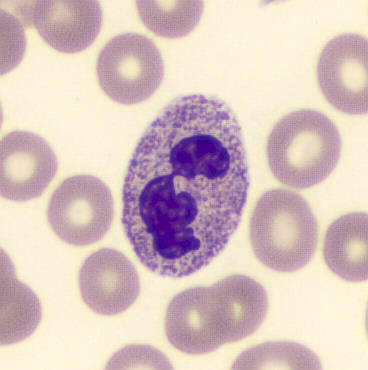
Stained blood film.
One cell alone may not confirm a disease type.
This is a neutrophil.